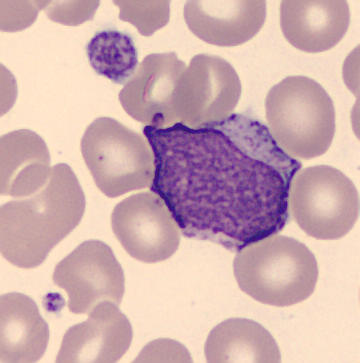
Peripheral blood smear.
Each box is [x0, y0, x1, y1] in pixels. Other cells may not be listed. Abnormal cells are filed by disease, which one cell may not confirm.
[144, 109, 298, 252]: myeloblast